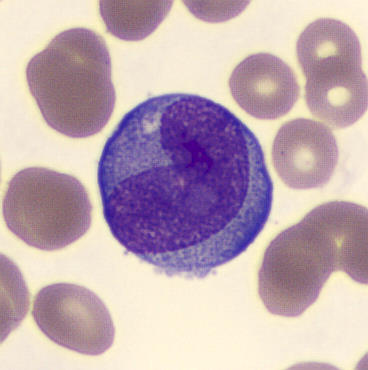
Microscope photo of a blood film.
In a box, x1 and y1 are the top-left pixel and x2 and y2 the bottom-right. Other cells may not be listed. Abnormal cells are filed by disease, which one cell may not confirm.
x1=97 y1=90 x2=272 y2=283: monoblast